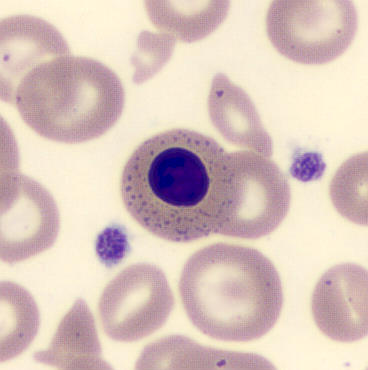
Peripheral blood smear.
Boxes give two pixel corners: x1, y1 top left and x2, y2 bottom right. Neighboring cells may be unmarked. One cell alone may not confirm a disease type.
x1=120 y1=126 x2=238 y2=243: erythroblast